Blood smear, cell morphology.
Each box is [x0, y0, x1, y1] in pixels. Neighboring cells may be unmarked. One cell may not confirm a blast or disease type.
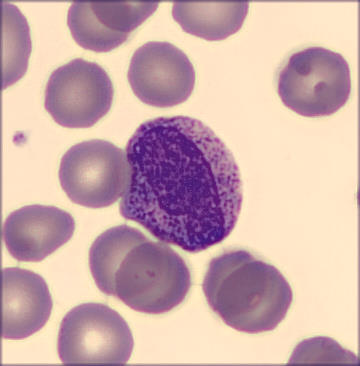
[117, 115, 244, 254]: myelocyte